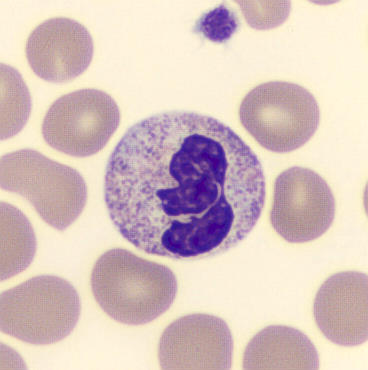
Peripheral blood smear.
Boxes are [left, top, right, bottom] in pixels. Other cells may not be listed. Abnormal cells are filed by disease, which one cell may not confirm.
Neutrophil: [103, 106, 267, 260]